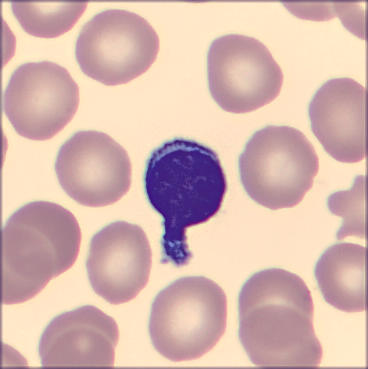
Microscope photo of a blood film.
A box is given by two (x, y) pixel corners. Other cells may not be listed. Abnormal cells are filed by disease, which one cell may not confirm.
Lymphocyte: (142, 134)-(226, 257)